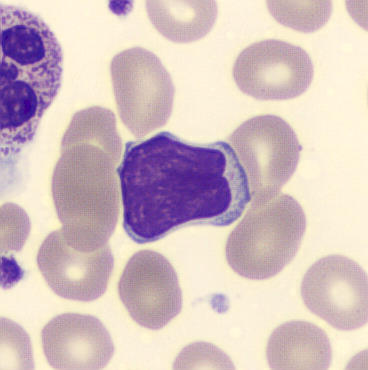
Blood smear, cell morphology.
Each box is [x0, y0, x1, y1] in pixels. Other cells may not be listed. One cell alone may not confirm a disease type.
Chronic lymphocytic leukemia cell: [117, 127, 249, 244]